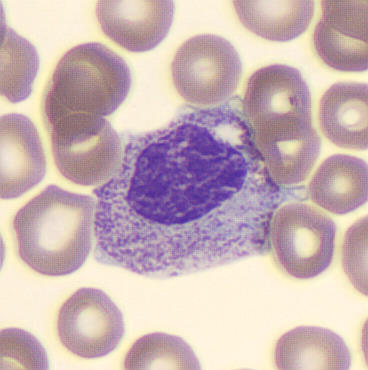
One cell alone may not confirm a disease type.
Microscope photo of a blood film.
Myelocyte.